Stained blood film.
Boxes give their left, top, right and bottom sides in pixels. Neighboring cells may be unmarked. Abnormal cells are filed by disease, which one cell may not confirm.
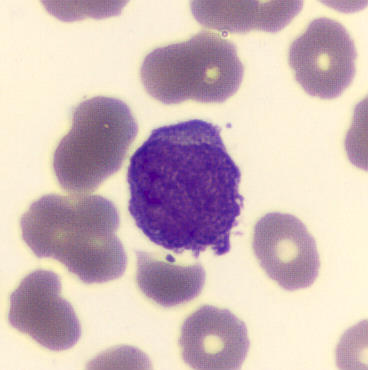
left=125, top=118, right=245, bottom=257: acute promyelocytic leukemia (AML-M3) cell